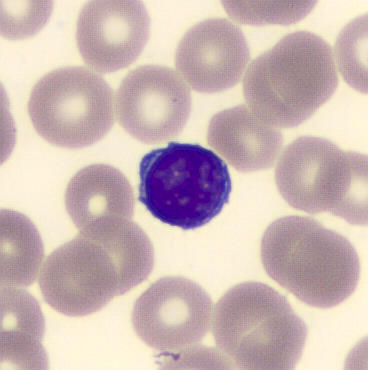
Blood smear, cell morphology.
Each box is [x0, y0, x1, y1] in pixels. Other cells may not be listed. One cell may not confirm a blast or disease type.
[135, 139, 235, 230]: lymphocyte